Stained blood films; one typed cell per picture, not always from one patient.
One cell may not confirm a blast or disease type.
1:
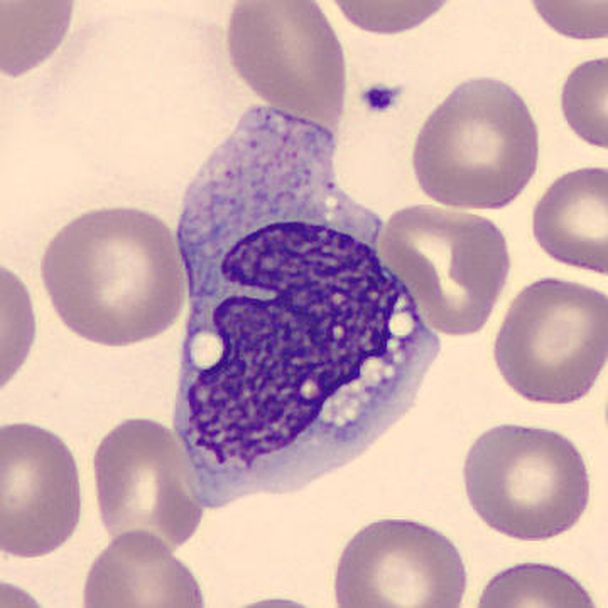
Monocyte.
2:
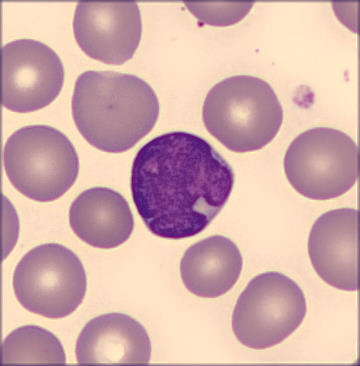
Follicular lymphoma cell.
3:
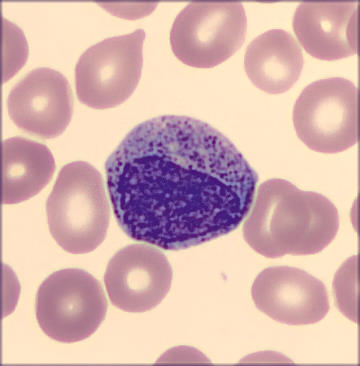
Myelocyte.